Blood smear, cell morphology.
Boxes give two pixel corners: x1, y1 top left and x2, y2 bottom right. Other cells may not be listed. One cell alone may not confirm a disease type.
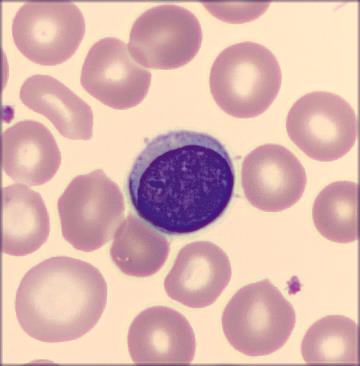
x1=126 y1=126 x2=235 y2=236: lymphocyte